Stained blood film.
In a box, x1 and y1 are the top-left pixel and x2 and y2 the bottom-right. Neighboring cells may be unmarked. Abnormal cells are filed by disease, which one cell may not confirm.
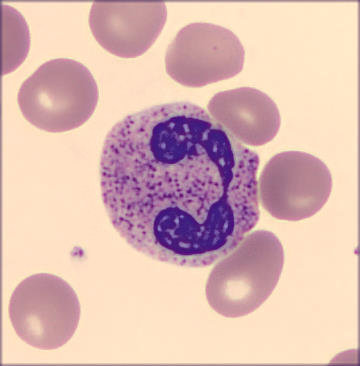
Neutrophil: x1=97 y1=99 x2=259 y2=271